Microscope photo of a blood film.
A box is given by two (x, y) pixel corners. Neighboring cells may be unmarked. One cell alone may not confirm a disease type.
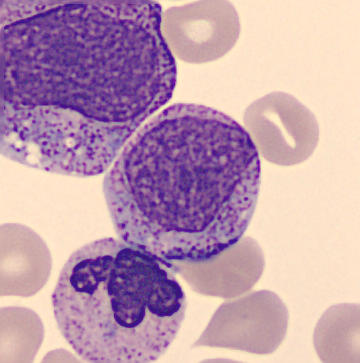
(0, 0)-(177, 179): promyelocyte
(102, 103)-(262, 266): promyelocyte